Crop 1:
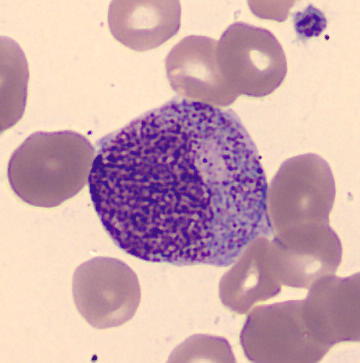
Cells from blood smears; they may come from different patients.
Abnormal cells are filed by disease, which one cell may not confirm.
Promyelocyte.
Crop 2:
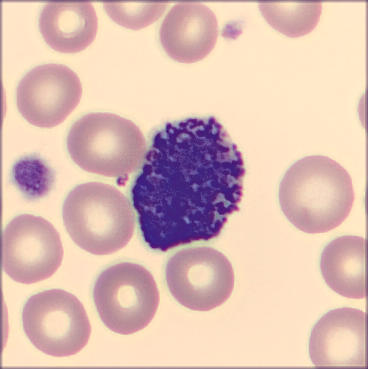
Basophil.
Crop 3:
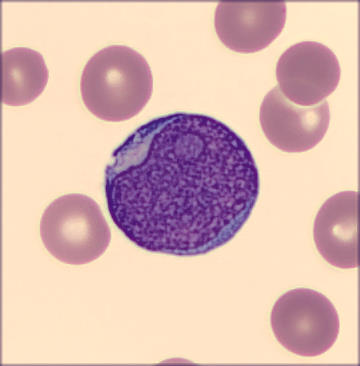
Lymphoblast.
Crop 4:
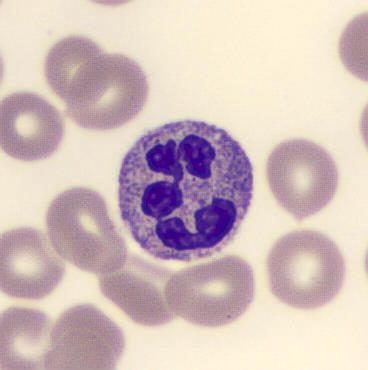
Neutrophil.
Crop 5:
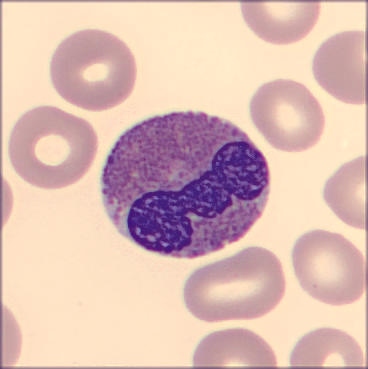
Eosinophil.
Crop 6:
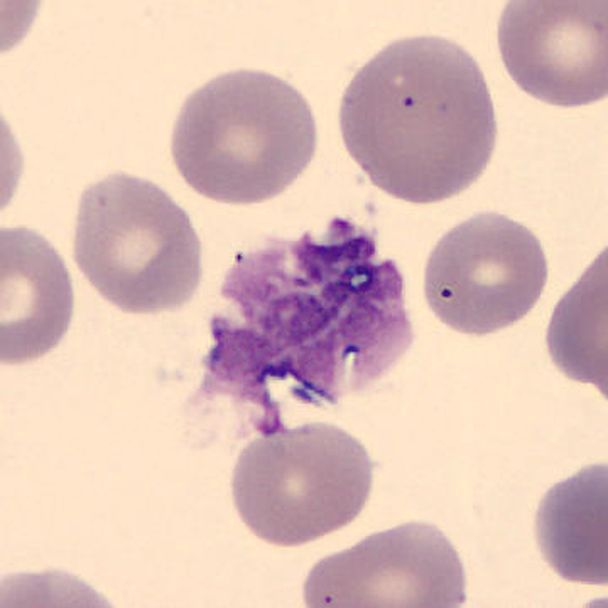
Lysed cell.